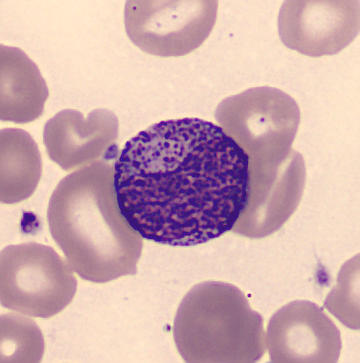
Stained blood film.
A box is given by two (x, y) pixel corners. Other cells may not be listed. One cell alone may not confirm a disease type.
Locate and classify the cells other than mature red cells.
Myelocyte: (110, 115)-(252, 248)